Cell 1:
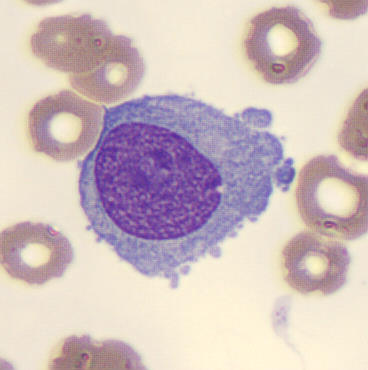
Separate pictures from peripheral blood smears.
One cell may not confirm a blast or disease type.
Monoblast.
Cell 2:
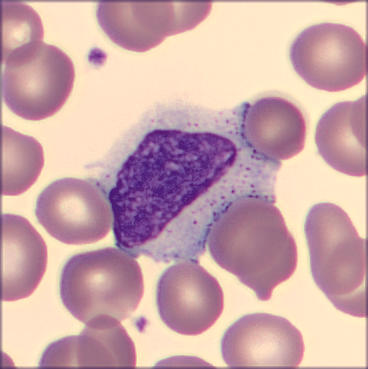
Large granular lymphocyte.
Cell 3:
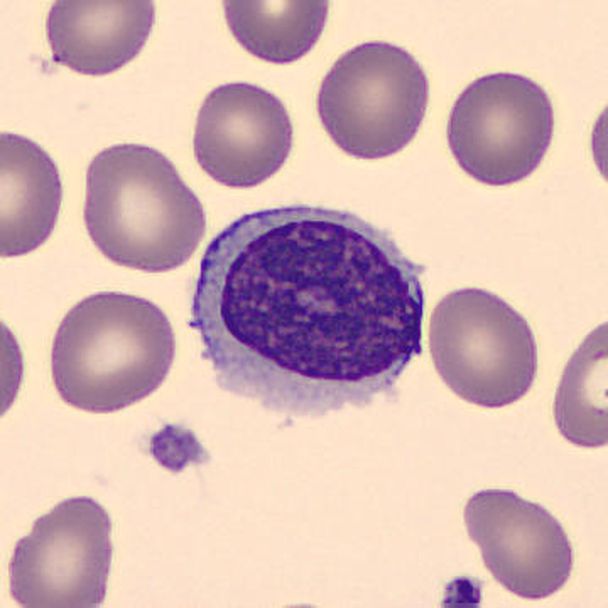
Marginal zone lymphoma cell.
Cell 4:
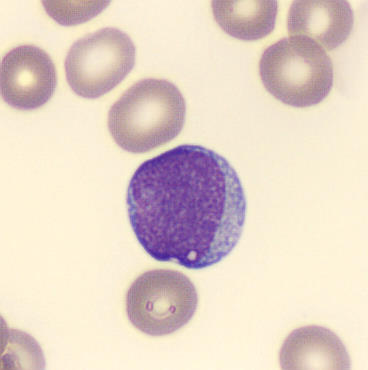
Undifferentiated blast.
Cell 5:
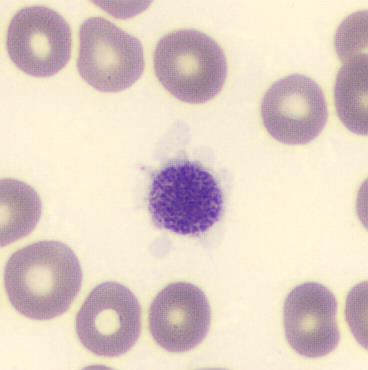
Giant platelet.
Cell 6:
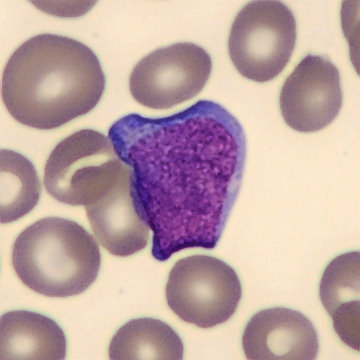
Undifferentiated blast.